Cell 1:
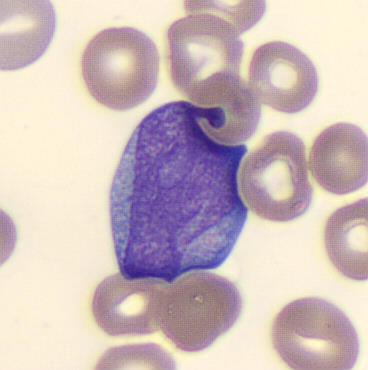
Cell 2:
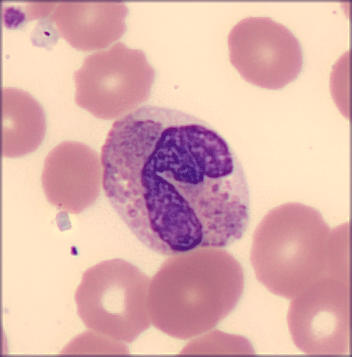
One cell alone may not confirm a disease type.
Cells from blood smears; they may come from different patients.
Cell 1: myeloblast
Cell 2: eosinophil